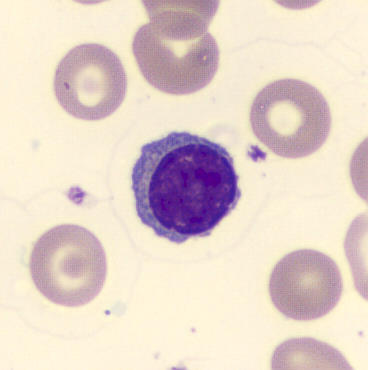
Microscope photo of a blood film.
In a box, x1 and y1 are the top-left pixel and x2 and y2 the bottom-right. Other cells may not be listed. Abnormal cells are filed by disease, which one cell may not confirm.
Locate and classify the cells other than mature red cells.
Lymphocyte: x1=129 y1=127 x2=241 y2=245